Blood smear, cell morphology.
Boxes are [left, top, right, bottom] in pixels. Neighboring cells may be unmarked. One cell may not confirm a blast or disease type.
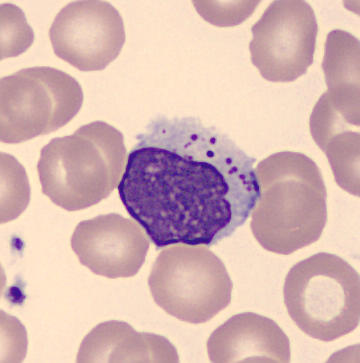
[116, 116, 259, 251]: large granular lymphocyte